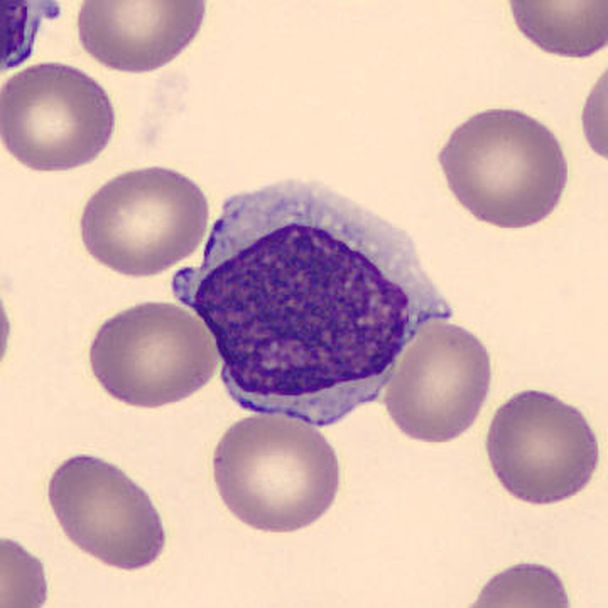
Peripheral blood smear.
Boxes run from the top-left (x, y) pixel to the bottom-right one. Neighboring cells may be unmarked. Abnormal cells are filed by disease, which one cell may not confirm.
Marginal zone lymphoma cell: (1, 1) to (54, 94)
Marginal zone lymphoma cell: (175, 177) to (447, 427)